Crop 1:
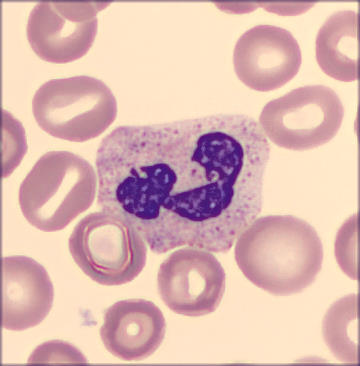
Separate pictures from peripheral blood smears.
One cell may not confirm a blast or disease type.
Neutrophil.
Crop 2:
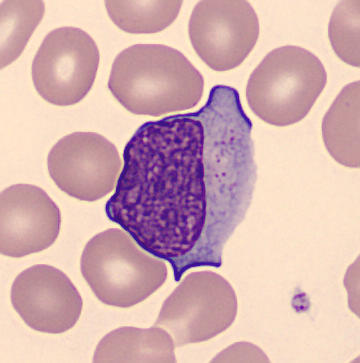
Large granular lymphocyte.